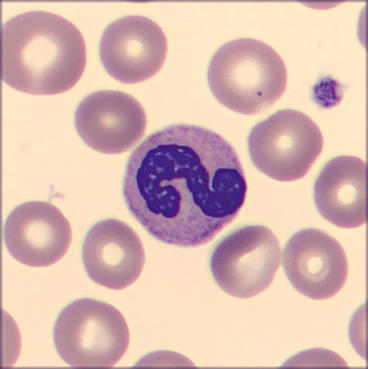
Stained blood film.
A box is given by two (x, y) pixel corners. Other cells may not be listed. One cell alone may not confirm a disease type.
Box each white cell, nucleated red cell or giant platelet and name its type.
Neutrophil: (121, 122)-(248, 248)